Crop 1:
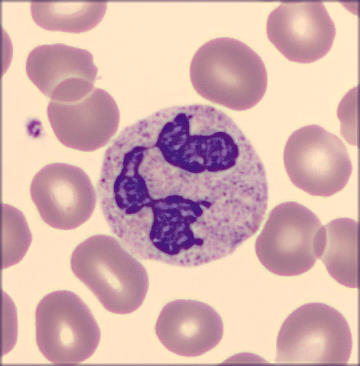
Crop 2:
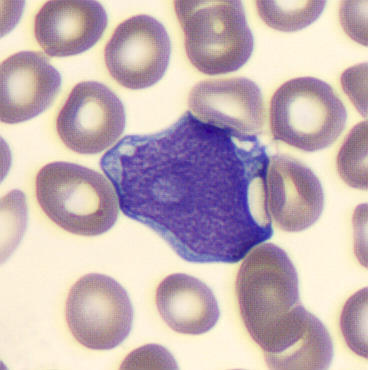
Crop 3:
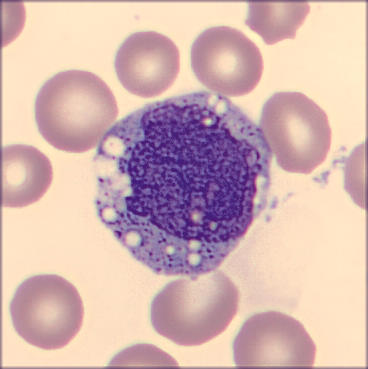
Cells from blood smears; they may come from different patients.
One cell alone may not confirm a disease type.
Crop 1: neutrophil
Crop 2: myeloblast
Crop 3: monocyte